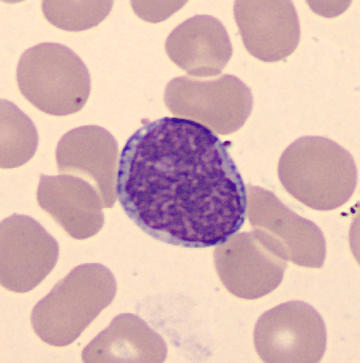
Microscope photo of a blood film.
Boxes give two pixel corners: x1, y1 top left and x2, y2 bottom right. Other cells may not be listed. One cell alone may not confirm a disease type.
Mantle cell lymphoma cell: x1=114 y1=115 x2=248 y2=251